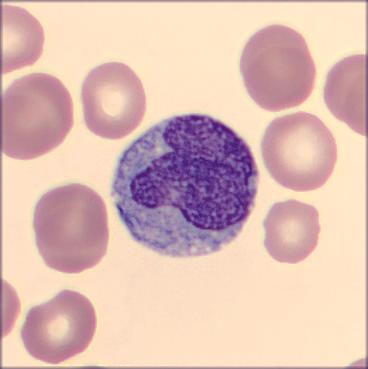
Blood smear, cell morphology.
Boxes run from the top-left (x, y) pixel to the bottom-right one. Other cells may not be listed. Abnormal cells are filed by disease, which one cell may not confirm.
(108, 111) to (260, 261): monocyte